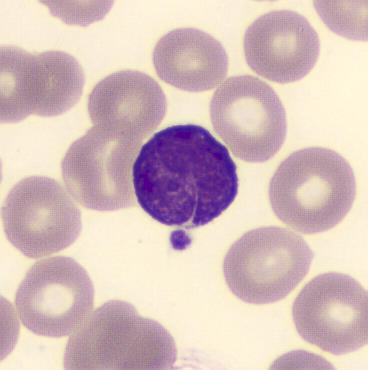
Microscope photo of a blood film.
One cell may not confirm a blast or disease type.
The cell is a follicular lymphoma cell.